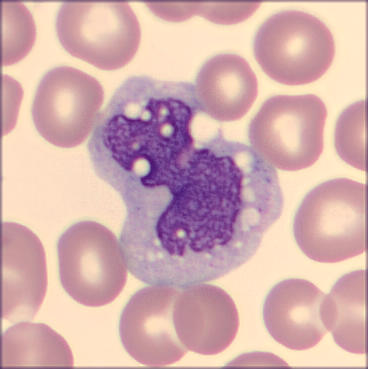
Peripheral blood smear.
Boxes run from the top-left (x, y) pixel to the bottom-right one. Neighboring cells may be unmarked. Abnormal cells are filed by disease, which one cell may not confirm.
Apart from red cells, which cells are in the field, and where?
Monocyte: (87, 71) to (278, 287)